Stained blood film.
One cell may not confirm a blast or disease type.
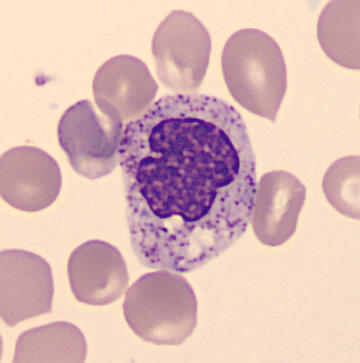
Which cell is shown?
This is a metamyelocyte.